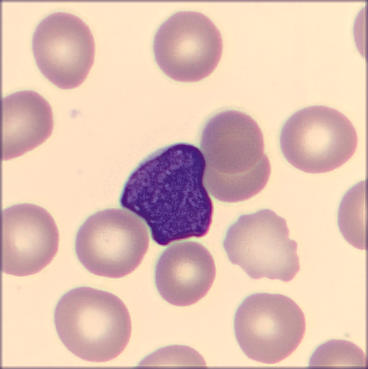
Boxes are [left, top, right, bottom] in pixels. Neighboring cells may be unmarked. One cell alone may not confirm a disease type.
Peripheral blood smear.
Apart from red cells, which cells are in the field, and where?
Follicular lymphoma cell: [119, 139, 213, 246]